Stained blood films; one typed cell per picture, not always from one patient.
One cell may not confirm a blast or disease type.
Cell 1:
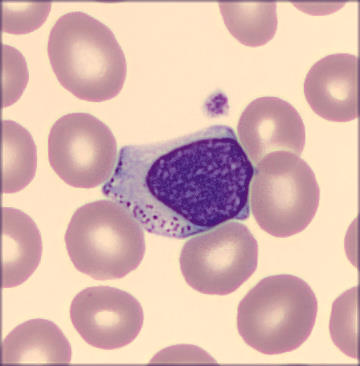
Large granular lymphocyte.
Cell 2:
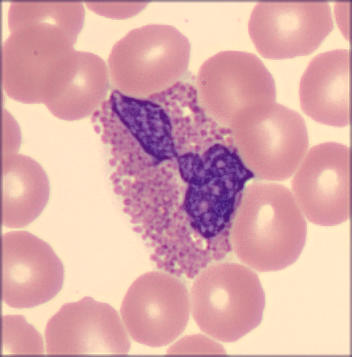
Eosinophil.
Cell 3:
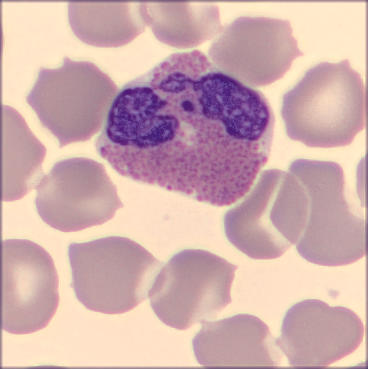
Eosinophil.
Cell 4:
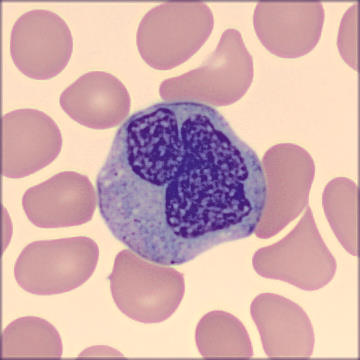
Monocyte.
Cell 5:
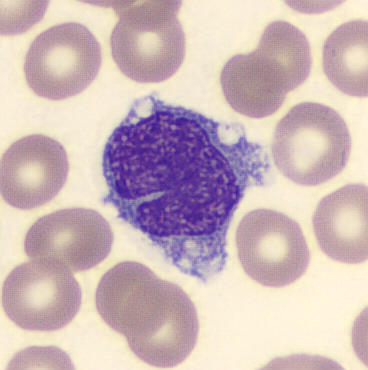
Monocyte.
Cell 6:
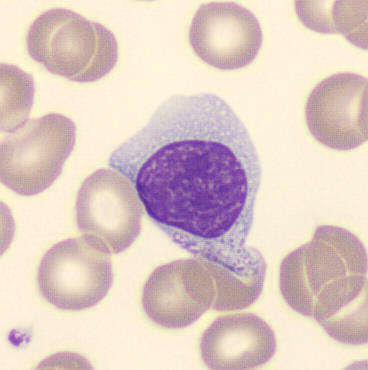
Hyperbasophilic/activated lymphocyte.